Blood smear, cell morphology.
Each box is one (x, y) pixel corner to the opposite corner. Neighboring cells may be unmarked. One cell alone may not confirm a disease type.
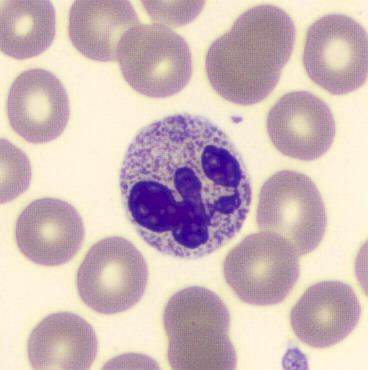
(117, 110) to (256, 261): neutrophil